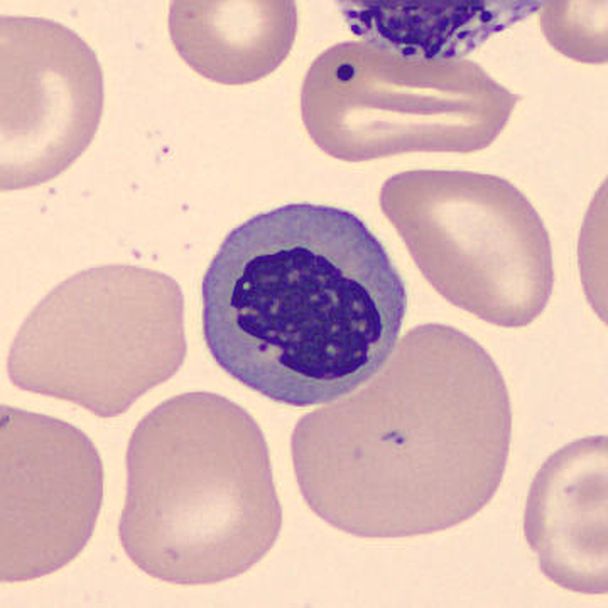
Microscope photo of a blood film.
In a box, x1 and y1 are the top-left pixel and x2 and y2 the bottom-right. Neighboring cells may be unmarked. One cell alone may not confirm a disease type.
Erythroblast: x1=203 y1=196 x2=407 y2=412